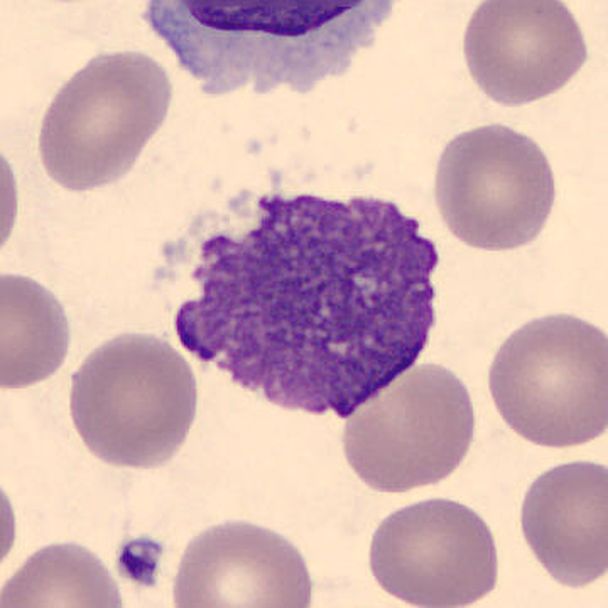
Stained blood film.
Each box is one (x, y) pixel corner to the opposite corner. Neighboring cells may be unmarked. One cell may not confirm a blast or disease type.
(176, 188) to (442, 417): lysed cell